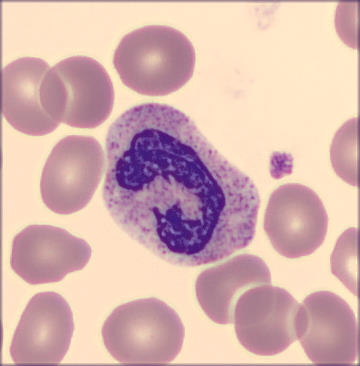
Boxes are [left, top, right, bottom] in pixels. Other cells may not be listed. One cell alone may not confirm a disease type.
Microscope photo of a blood film.
Neutrophil: [100, 102, 258, 268]